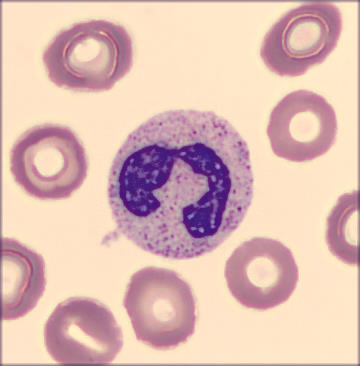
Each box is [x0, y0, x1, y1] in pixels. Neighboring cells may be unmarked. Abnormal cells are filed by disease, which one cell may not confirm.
Microscope photo of a blood film.
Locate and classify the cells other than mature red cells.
Neutrophil: [104, 108, 253, 261]